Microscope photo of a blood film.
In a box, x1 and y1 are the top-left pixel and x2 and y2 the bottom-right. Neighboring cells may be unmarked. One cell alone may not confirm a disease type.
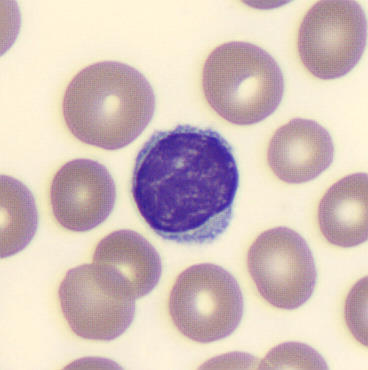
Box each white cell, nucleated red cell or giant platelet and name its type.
Chronic lymphocytic leukemia cell: x1=129 y1=121 x2=243 y2=247